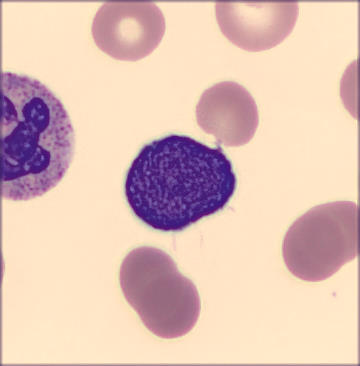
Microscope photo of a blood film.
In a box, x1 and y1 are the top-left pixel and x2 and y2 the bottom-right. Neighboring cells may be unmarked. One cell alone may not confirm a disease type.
x1=0 y1=70 x2=74 y2=202: neutrophil
x1=123 y1=131 x2=237 y2=234: lymphoblast